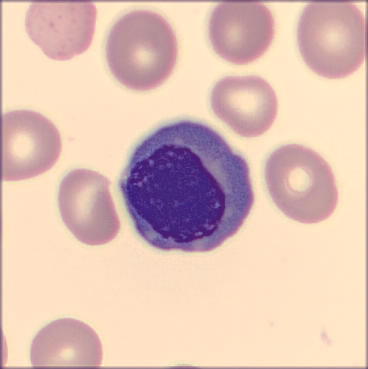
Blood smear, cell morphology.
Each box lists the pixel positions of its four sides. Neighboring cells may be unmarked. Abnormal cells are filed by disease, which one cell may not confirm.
Erythroblast: left=116, top=117, right=255, bottom=256